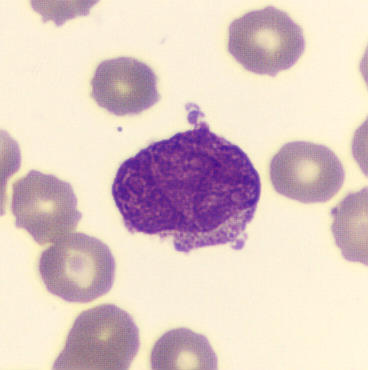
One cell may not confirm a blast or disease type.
Blood smear, cell morphology.
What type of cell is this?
The cell is an acute promyelocytic leukemia (AML-M3) cell.